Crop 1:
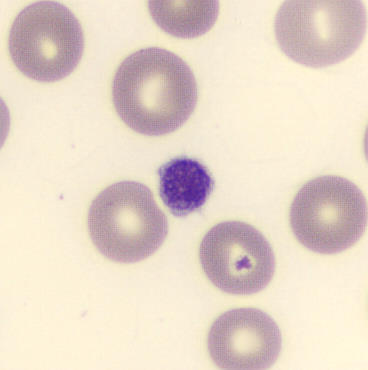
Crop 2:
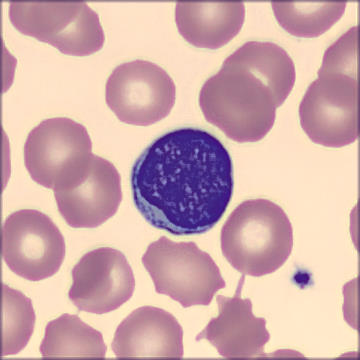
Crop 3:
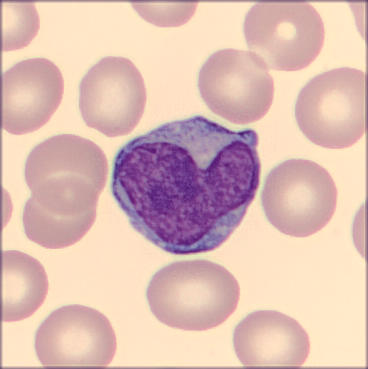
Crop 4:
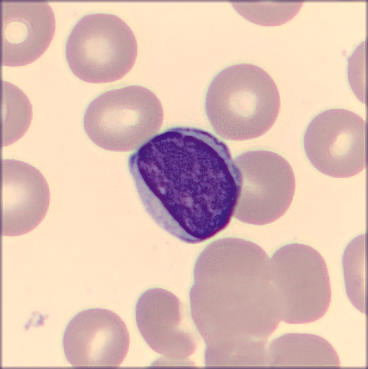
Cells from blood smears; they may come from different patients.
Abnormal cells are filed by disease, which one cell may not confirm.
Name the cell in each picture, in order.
Crop 1: giant platelet
Crop 2: chronic lymphocytic leukemia cell
Crop 3: hyperbasophilic/activated lymphocyte
Crop 4: chronic lymphocytic leukemia cell